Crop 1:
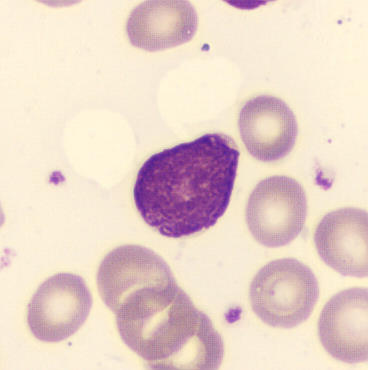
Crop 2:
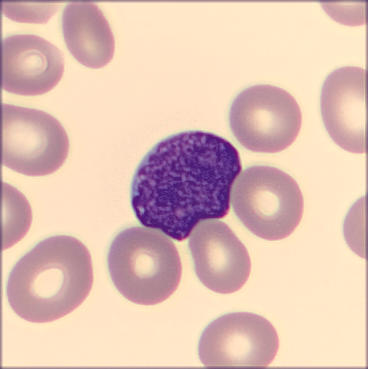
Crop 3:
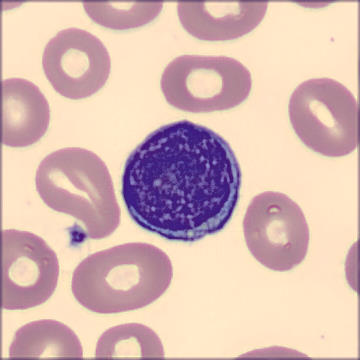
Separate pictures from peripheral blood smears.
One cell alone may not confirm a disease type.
Crop 1: lymphoblast
Crop 2: lymphoblast
Crop 3: lymphocyte